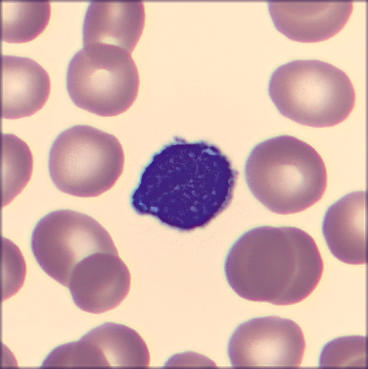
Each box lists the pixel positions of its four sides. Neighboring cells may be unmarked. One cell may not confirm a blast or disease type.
Microscope photo of a blood film.
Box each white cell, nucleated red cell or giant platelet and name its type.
Lymphocyte: left=129, top=134, right=236, bottom=231